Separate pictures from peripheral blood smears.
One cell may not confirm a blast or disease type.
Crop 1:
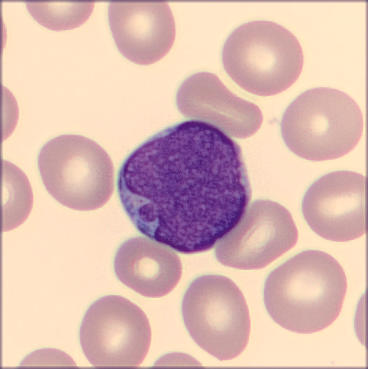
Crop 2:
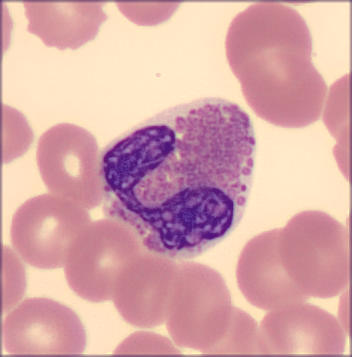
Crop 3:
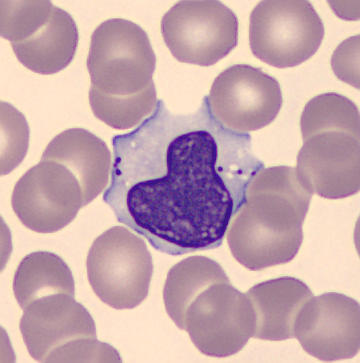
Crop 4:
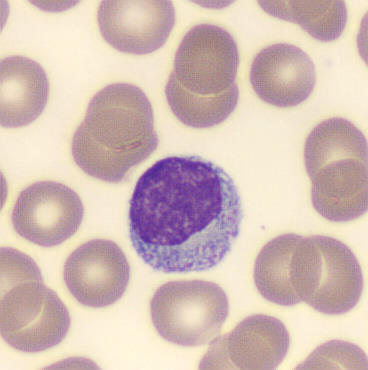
Crop 1: lymphoblast
Crop 2: eosinophil
Crop 3: large granular lymphocyte
Crop 4: large granular lymphocyte